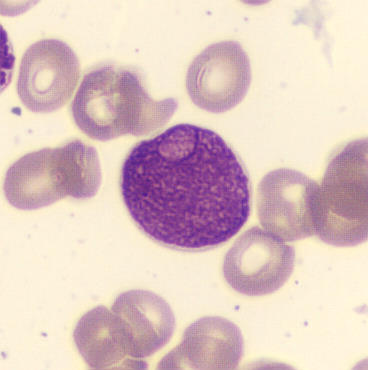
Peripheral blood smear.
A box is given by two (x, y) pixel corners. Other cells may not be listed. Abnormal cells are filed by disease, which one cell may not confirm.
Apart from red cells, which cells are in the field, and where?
Lymphoblast: (118, 121)-(254, 254)